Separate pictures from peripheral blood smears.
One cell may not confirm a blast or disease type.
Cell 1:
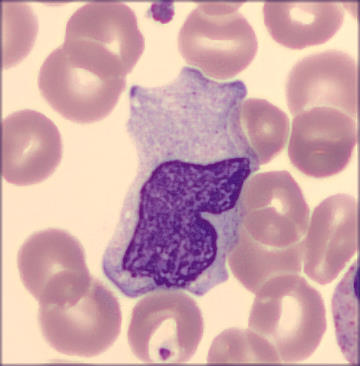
Monocyte.
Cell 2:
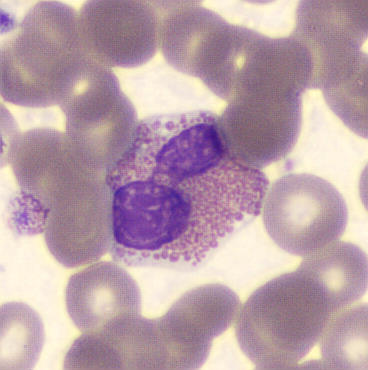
Eosinophil.
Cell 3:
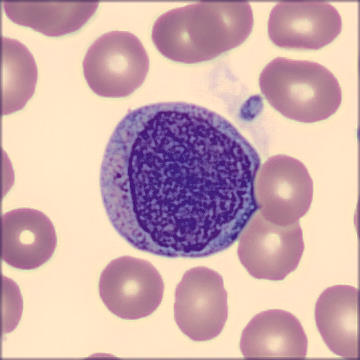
Acute promyelocytic leukemia (AML-M3) cell.
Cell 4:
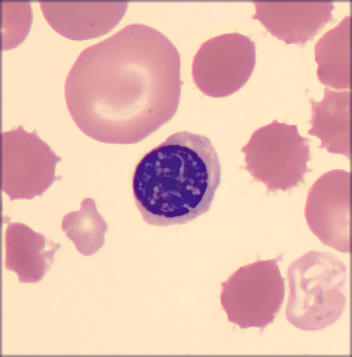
Erythroblast.
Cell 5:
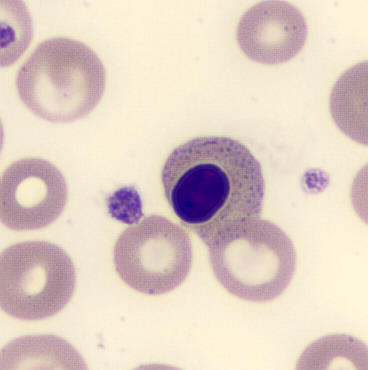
Erythroblast.
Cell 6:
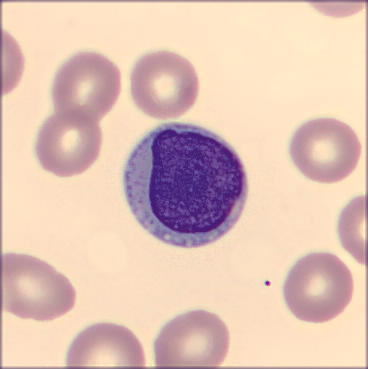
Lymphocyte.
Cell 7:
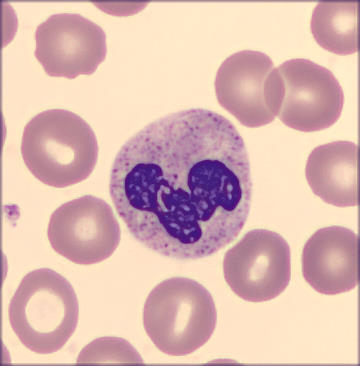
Neutrophil.
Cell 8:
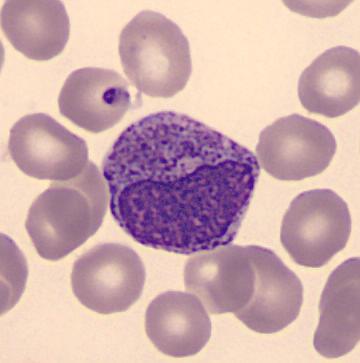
Myelocyte.